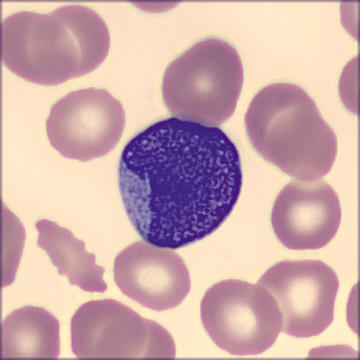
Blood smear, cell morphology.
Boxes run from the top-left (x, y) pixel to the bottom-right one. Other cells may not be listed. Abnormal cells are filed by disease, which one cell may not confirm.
Undifferentiated blast: (114, 115) to (245, 251)